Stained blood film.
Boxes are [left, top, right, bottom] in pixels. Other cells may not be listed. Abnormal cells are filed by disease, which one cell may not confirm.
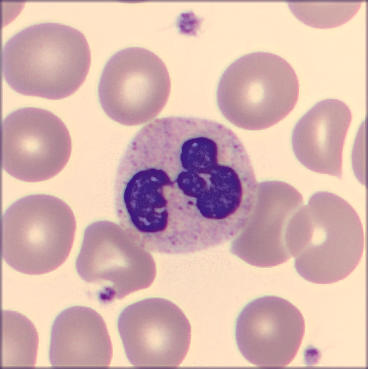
Neutrophil: [114, 114, 258, 258]